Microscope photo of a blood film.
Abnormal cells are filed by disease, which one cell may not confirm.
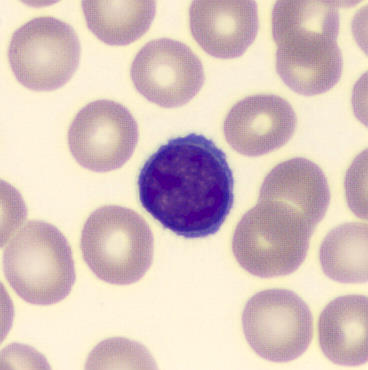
Cell type: marginal zone lymphoma cell.